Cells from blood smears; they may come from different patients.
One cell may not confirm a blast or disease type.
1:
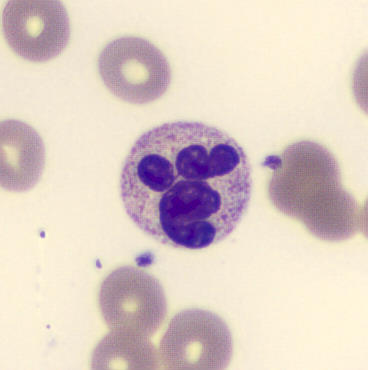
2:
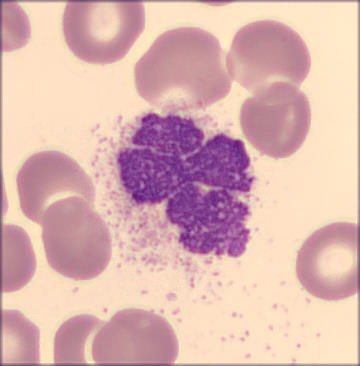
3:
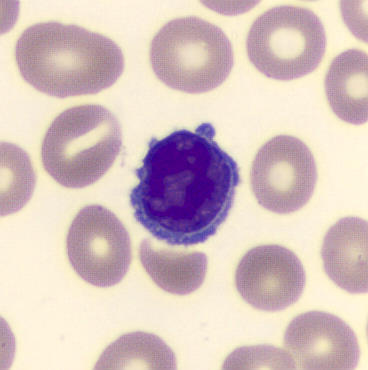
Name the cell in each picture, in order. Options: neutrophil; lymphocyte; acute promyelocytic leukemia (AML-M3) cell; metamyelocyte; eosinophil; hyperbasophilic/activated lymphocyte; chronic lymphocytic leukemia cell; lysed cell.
1: neutrophil
2: lysed cell
3: lymphocyte